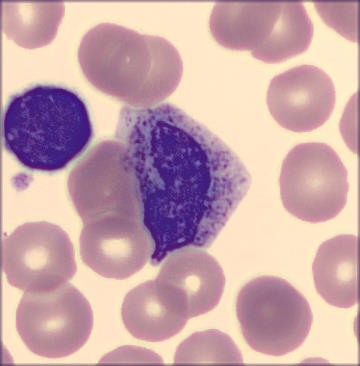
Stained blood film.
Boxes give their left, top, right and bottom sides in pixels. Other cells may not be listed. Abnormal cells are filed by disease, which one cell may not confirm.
left=0, top=73, right=87, bottom=163: lymphocyte
left=117, top=102, right=250, bottom=263: metamyelocyte